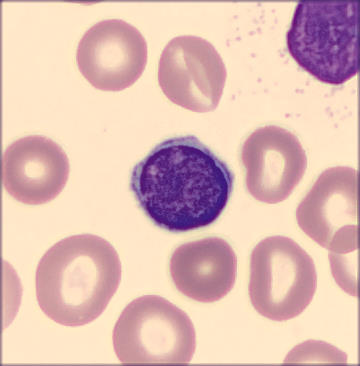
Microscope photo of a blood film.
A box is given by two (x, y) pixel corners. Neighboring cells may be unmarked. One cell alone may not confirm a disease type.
(129, 133)-(235, 234): chronic lymphocytic leukemia cell